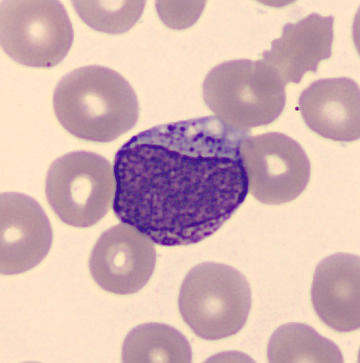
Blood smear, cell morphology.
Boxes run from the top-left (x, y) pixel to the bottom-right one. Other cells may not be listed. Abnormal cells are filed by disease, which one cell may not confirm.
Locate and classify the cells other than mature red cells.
Myelocyte: (110, 114) to (252, 247)